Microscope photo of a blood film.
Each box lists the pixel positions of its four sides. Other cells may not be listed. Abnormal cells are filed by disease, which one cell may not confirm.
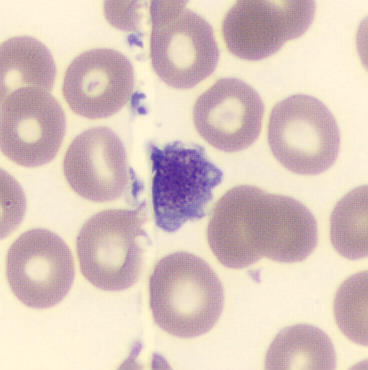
Giant platelet: left=147, top=137, right=223, bottom=232